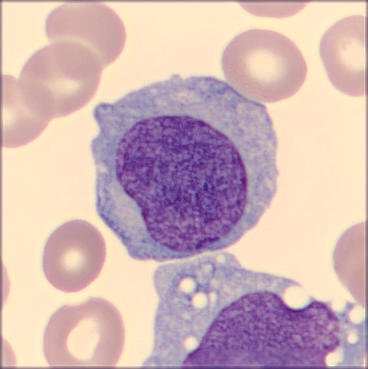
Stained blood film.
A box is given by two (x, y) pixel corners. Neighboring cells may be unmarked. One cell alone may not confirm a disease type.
(89, 72)-(276, 262): monoblast
(139, 280)-(359, 369): monoblast